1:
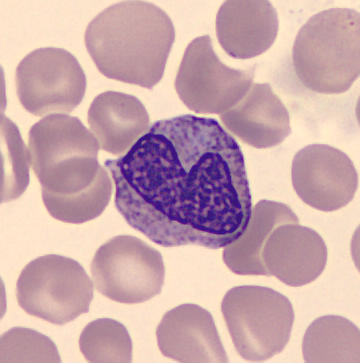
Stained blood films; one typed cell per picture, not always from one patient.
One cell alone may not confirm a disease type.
Metamyelocyte.
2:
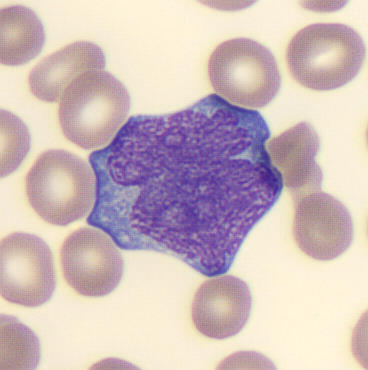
Undifferentiated blast.